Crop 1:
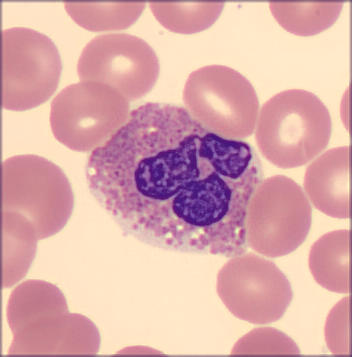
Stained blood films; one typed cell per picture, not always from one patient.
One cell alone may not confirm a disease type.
Eosinophil.
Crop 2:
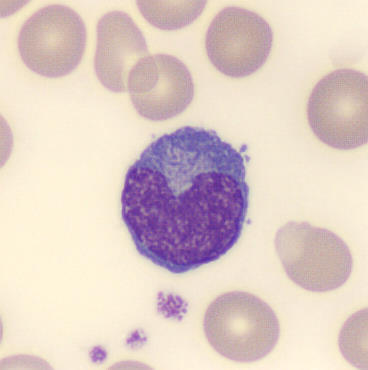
Hyperbasophilic/activated lymphocyte.